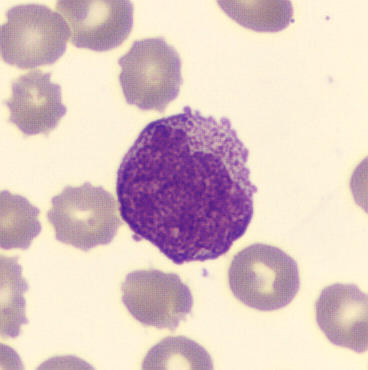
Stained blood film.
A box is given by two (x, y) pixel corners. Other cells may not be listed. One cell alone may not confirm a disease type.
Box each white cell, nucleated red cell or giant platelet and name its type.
Acute promyelocytic leukemia (AML-M3) cell: (113, 107)-(258, 266)